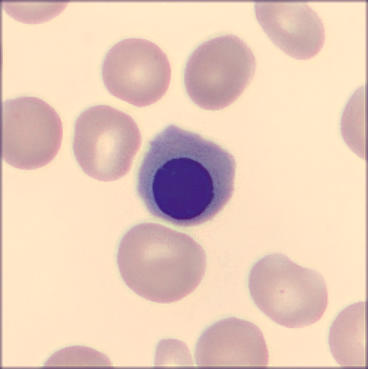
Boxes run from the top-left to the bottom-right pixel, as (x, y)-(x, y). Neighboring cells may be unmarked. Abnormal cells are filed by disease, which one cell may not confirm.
Blood smear, cell morphology.
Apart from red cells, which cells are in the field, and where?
Erythroblast: (136, 124)-(236, 226)